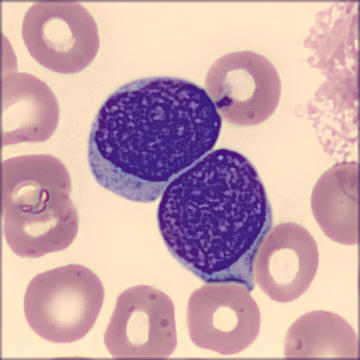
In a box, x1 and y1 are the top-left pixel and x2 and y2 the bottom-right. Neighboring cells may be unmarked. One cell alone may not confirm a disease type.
Peripheral blood smear.
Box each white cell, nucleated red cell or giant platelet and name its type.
Undifferentiated blast: x1=84 y1=66 x2=226 y2=180
Undifferentiated blast: x1=157 y1=149 x2=273 y2=288